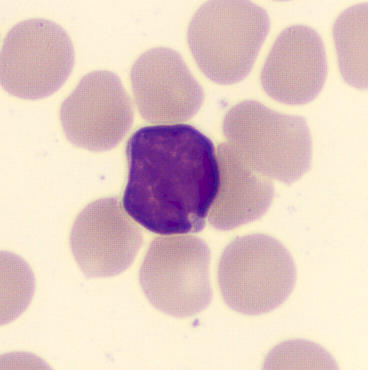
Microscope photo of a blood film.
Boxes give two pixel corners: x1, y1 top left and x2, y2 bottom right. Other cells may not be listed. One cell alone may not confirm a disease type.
Follicular lymphoma cell: x1=122 y1=121 x2=221 y2=236